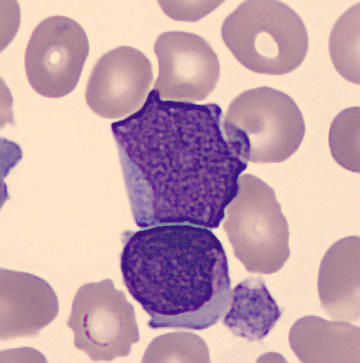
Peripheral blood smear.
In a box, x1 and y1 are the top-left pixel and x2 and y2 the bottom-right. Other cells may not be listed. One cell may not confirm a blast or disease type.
Myeloblast: x1=110 y1=91 x2=246 y2=234
Myeloblast: x1=113 y1=233 x2=198 y2=316